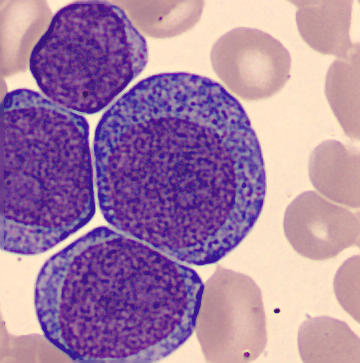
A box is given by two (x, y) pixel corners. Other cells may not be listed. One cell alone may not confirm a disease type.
Blood smear, cell morphology.
Monoblast: (0, 86)-(94, 257)
Monoblast: (31, 1)-(146, 116)
Monoblast: (33, 227)-(203, 362)
Monoblast: (91, 68)-(265, 267)
4 cells are marked: monoblast (4).